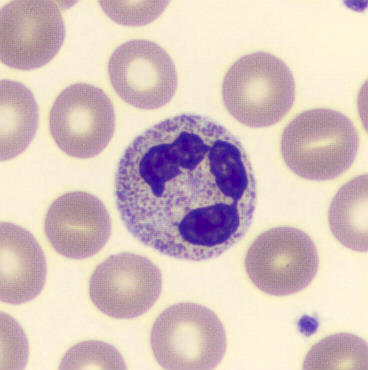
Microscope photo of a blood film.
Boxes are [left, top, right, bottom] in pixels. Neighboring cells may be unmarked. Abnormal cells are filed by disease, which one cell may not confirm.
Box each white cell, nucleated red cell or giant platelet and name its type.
Neutrophil: [113, 110, 260, 264]